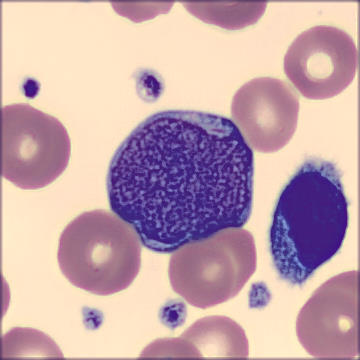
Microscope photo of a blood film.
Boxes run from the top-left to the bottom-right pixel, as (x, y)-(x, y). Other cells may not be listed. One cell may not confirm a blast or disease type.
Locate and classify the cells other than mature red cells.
Myeloblast: (105, 105)-(254, 252)
Lymphocyte: (267, 153)-(343, 288)